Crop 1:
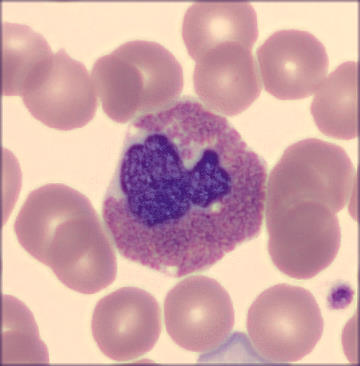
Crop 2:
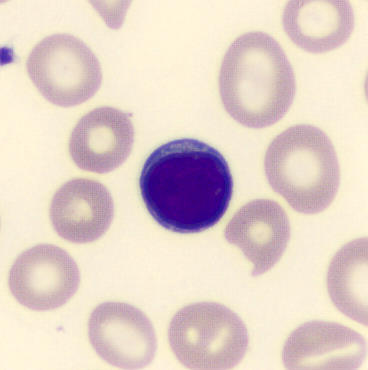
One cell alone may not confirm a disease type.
Stained blood films; one typed cell per picture, not always from one patient.
Crop 1: eosinophil
Crop 2: lymphocyte